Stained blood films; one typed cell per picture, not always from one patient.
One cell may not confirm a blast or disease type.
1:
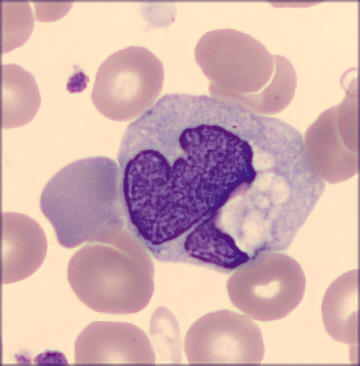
Monocyte.
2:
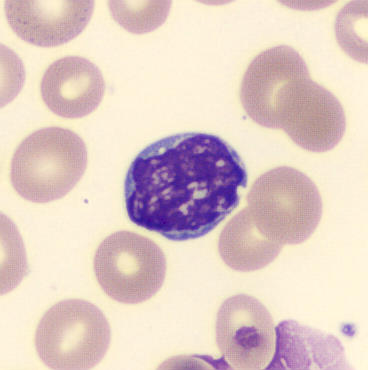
Lysed cell.
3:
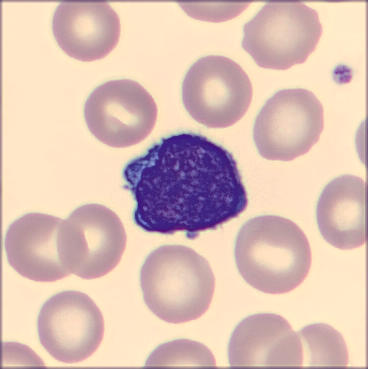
Lymphocyte.